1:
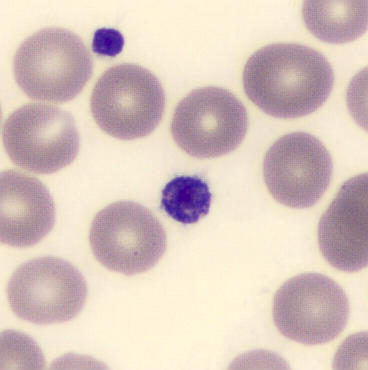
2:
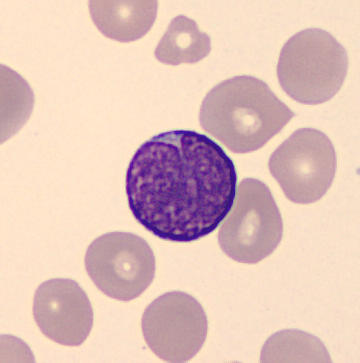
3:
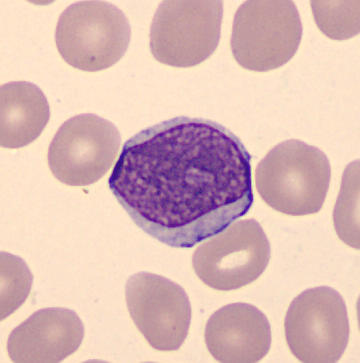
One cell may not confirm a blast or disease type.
Separate pictures from peripheral blood smears.
1: giant platelet
2: lymphoblast
3: mantle cell lymphoma cell